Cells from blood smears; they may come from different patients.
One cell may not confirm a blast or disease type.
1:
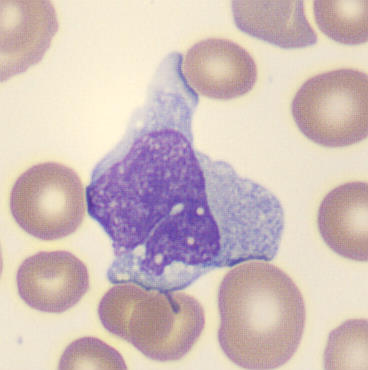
Monocyte.
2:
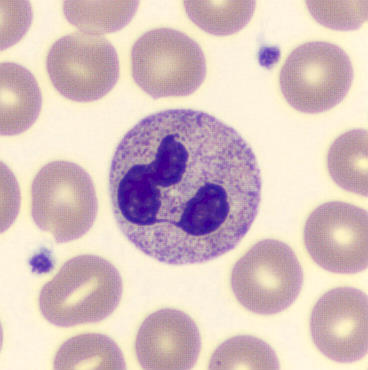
Neutrophil.
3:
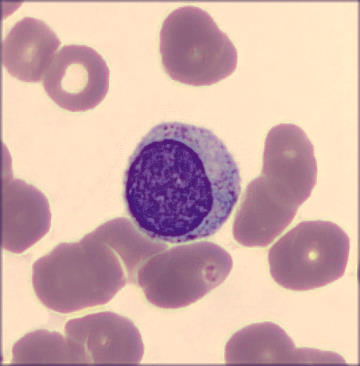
Large granular lymphocyte.
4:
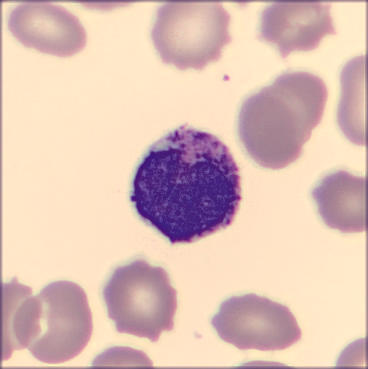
Basophil.